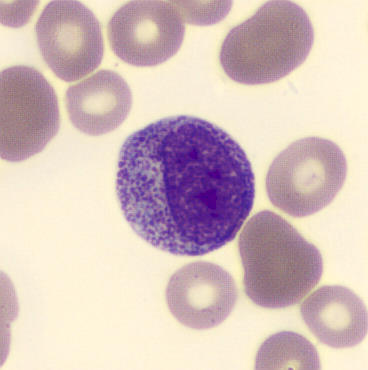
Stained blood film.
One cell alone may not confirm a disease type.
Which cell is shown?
The cell is a myelocyte.